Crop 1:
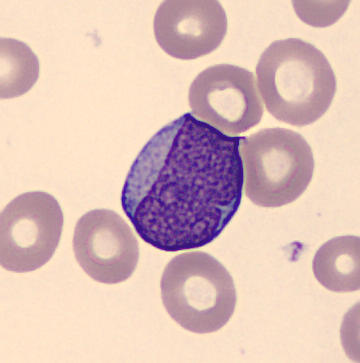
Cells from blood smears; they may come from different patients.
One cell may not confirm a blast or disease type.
Myeloblast.
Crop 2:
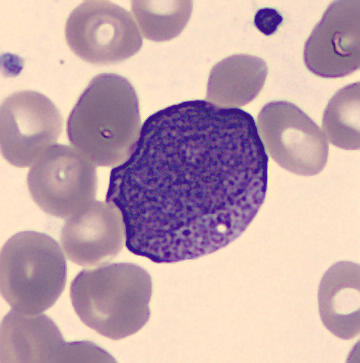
Acute promyelocytic leukemia (AML-M3) cell.
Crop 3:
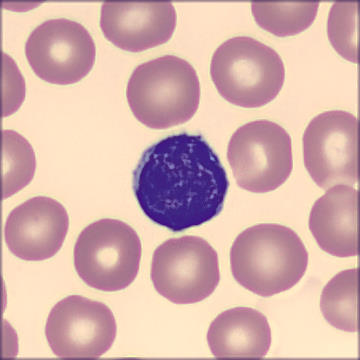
Chronic lymphocytic leukemia cell.
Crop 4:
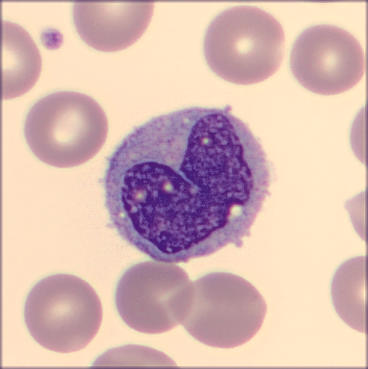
Monocyte.